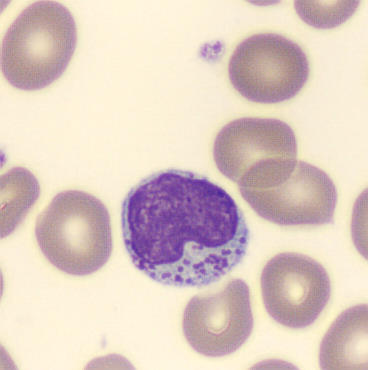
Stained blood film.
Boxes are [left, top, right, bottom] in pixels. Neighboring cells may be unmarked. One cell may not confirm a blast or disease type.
[117, 164, 250, 291]: large granular lymphocyte